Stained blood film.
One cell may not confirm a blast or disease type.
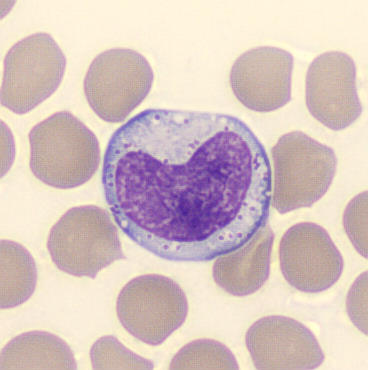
The cell is a hyperbasophilic/activated lymphocyte.